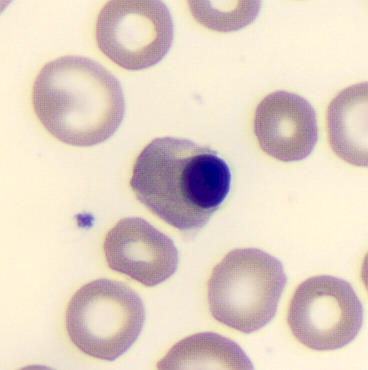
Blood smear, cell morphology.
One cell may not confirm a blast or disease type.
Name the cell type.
This is an erythroblast.